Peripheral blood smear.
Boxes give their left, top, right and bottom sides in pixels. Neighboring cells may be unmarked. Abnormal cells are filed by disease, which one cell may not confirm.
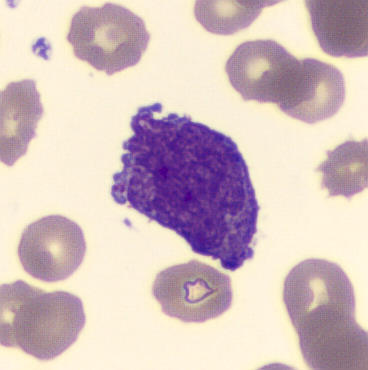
Acute promyelocytic leukemia (AML-M3) cell: left=109, top=103, right=261, bottom=272